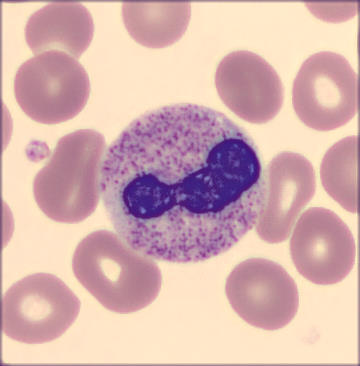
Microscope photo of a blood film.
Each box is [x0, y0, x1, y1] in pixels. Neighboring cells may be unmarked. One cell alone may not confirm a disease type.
[98, 102, 266, 266]: neutrophil